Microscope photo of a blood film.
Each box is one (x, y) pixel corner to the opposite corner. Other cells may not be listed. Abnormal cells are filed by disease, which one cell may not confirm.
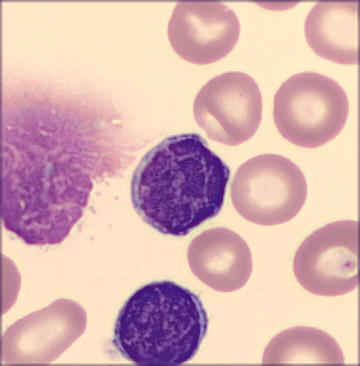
Chronic lymphocytic leukemia cell: (108, 278) to (208, 364)
Chronic lymphocytic leukemia cell: (128, 132) to (228, 237)